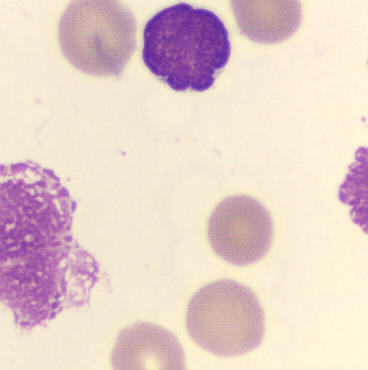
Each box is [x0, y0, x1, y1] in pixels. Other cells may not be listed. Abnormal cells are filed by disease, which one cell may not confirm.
Peripheral blood smear.
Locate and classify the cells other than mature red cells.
Lysed cell: [0, 133, 98, 343]
Follicular lymphoma cell: [138, 0, 233, 94]